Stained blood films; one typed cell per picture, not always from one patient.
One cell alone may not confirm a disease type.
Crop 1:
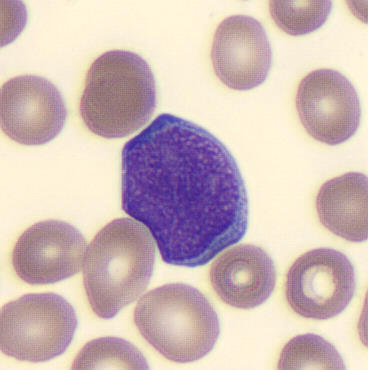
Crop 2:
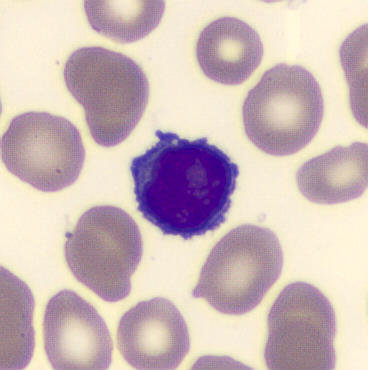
Crop 1: myeloblast
Crop 2: lymphocyte